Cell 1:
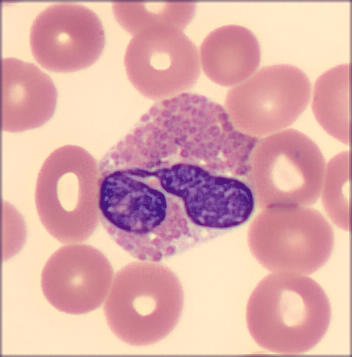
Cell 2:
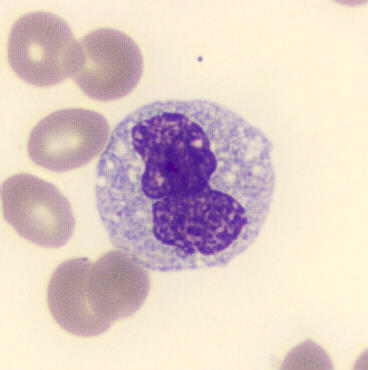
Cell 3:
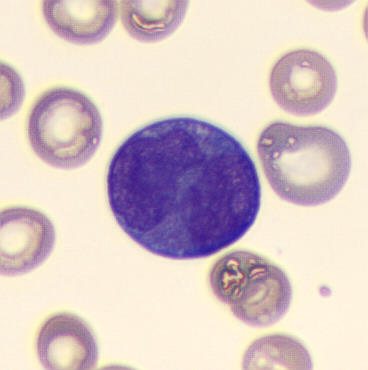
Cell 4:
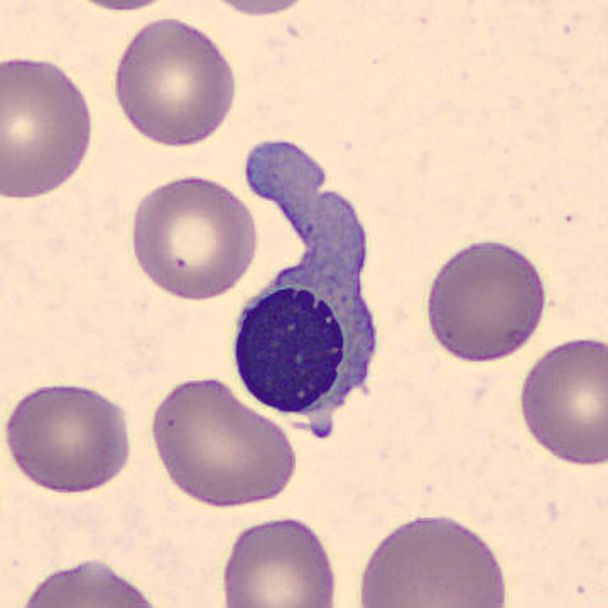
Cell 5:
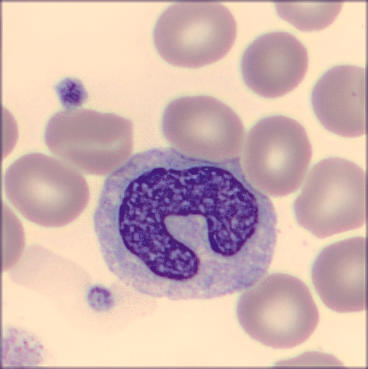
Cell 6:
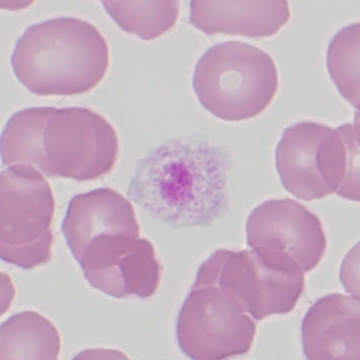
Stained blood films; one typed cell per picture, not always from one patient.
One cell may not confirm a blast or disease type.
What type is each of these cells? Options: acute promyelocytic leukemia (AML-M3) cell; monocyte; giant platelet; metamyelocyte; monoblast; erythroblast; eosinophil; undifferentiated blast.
Cell 1: eosinophil
Cell 2: monocyte
Cell 3: acute promyelocytic leukemia (AML-M3) cell
Cell 4: erythroblast
Cell 5: monocyte
Cell 6: giant platelet